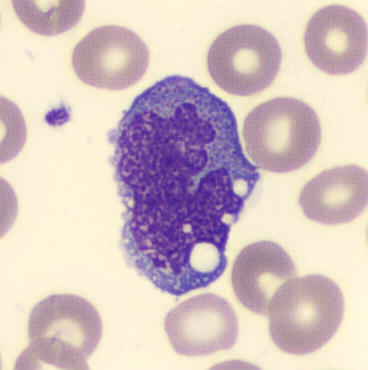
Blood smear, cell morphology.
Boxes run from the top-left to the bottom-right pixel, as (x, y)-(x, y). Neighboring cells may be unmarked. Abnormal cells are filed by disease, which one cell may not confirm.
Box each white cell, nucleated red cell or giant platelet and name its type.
Monocyte: (105, 70)-(261, 297)